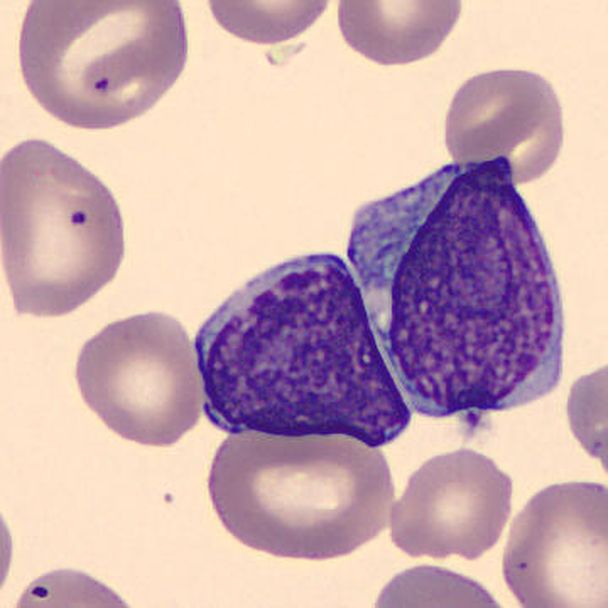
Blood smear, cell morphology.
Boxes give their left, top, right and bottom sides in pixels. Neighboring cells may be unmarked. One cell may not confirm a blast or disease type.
Myeloblast: left=193, top=250, right=411, bottom=449
Myeloblast: left=342, top=157, right=567, bottom=420